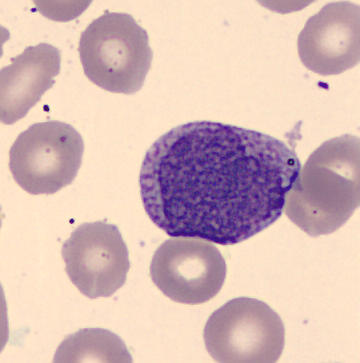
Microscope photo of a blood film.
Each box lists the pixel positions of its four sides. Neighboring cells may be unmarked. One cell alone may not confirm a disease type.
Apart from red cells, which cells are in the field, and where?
Acute promyelocytic leukemia (AML-M3) cell: left=136, top=118, right=298, bottom=247